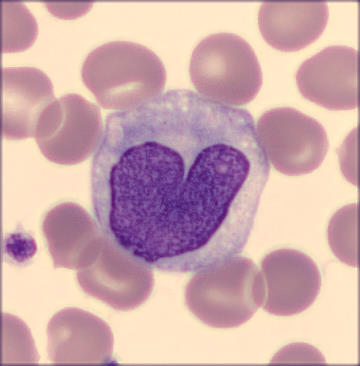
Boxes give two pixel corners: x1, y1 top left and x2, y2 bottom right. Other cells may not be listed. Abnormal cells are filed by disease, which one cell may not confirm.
Blood smear, cell morphology.
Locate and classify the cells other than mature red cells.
Monocyte: x1=90 y1=86 x2=268 y2=277